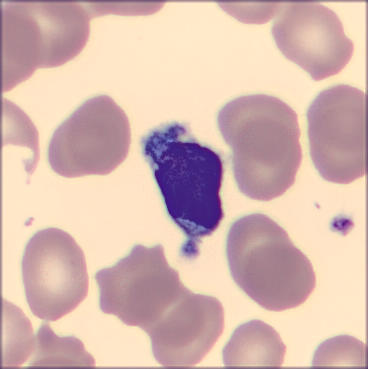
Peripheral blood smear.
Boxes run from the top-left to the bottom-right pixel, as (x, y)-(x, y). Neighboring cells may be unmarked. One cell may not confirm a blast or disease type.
(139, 120)-(225, 239): lymphocyte